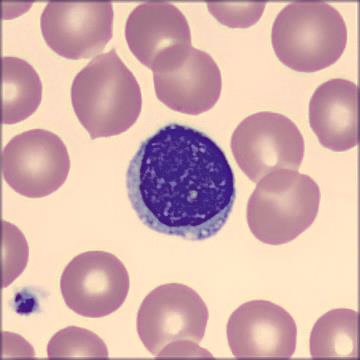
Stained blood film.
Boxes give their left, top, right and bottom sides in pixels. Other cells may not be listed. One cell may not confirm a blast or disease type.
left=125, top=121, right=237, bottom=242: chronic lymphocytic leukemia cell